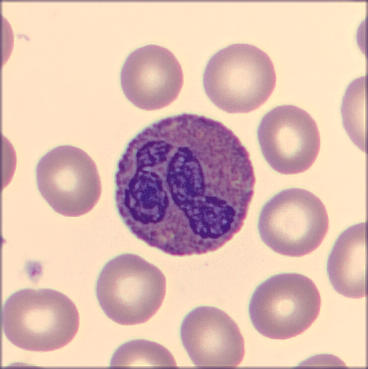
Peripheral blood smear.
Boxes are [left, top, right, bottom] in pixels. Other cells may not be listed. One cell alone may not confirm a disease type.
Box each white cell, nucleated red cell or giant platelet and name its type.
Eosinophil: [112, 112, 256, 260]